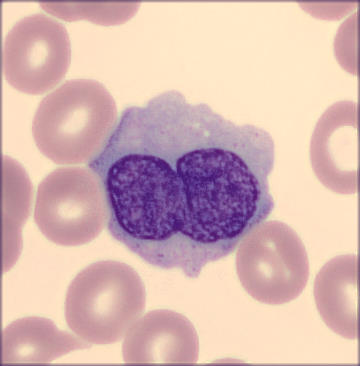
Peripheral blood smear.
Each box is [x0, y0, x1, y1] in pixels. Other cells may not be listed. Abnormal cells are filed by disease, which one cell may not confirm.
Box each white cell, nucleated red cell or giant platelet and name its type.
Monocyte: [91, 92, 275, 278]